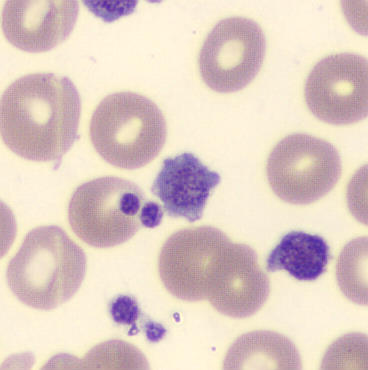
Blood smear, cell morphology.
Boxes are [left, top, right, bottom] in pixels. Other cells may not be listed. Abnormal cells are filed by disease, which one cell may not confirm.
Giant platelet: [151, 152, 222, 222]
Giant platelet: [257, 217, 334, 289]